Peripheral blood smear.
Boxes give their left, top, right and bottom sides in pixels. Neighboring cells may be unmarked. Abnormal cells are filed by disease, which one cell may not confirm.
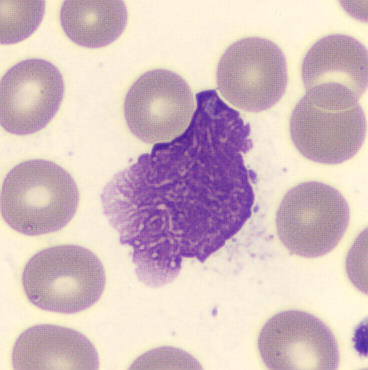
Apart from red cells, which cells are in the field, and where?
Lysed cell: left=99, top=88, right=260, bottom=290